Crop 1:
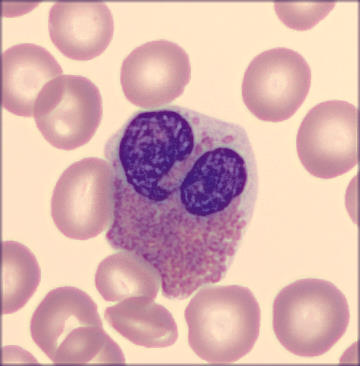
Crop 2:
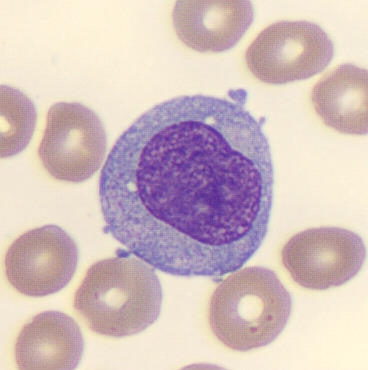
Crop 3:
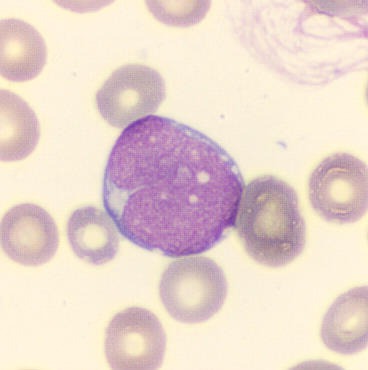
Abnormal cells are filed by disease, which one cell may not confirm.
Separate pictures from peripheral blood smears.
Crop 1: eosinophil
Crop 2: monoblast
Crop 3: lymphoblast